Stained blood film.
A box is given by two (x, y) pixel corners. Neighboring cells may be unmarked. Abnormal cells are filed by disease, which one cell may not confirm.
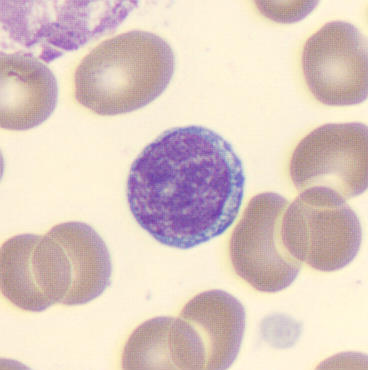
Lysed cell: (0, 0)-(155, 63)
Chronic lymphocytic leukemia cell: (124, 121)-(250, 253)